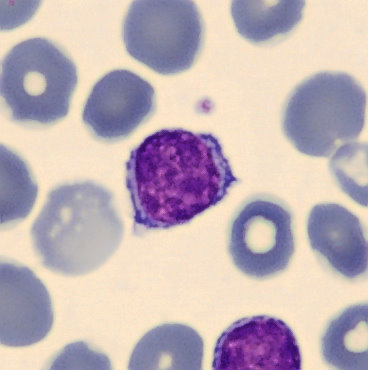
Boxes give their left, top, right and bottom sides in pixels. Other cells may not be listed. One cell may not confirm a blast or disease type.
Blood smear, cell morphology.
left=123, top=124, right=237, bottom=232: chronic lymphocytic leukemia cell
left=205, top=313, right=305, bottom=369: chronic lymphocytic leukemia cell